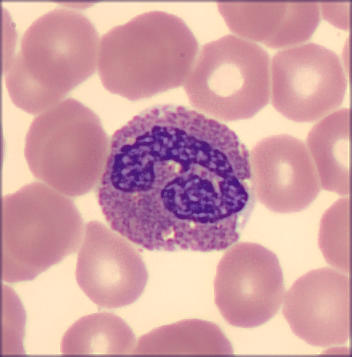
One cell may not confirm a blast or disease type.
Blood smear, cell morphology.
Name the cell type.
Eosinophil.